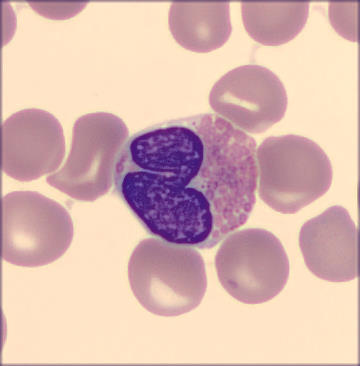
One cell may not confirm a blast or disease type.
Blood smear, cell morphology.
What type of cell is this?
This is an eosinophil.